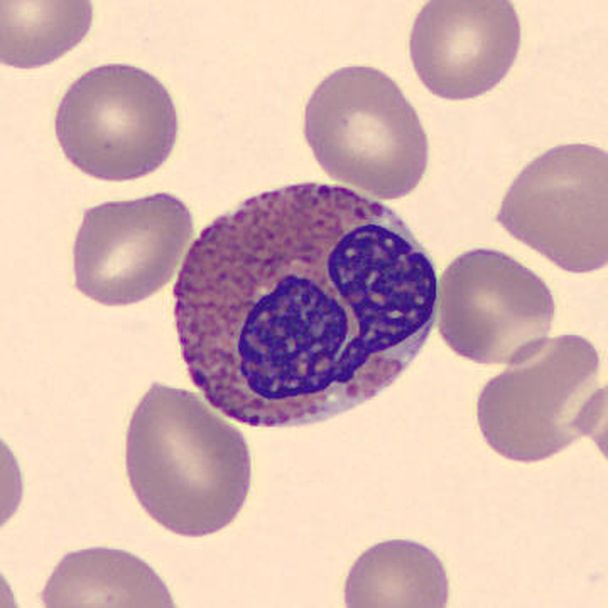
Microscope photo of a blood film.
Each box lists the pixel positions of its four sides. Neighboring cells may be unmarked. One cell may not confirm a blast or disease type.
left=172, top=175, right=442, bottom=428: eosinophil